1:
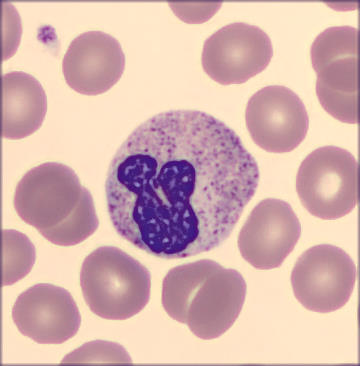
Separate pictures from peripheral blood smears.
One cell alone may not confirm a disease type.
Neutrophil.
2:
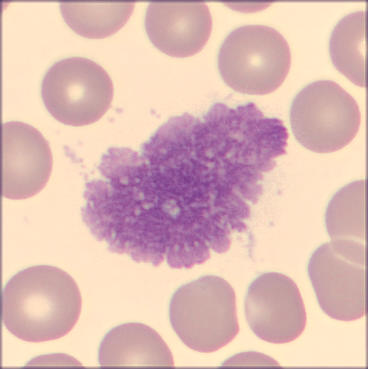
Lysed cell.
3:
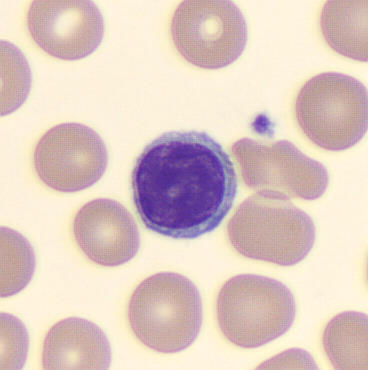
Chronic lymphocytic leukemia cell.
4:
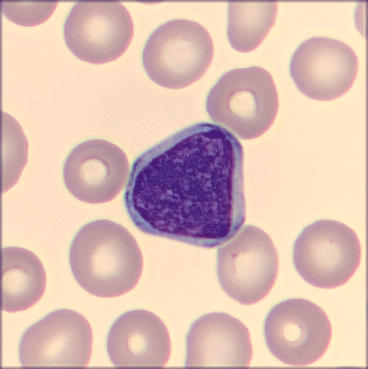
Chronic lymphocytic leukemia cell.